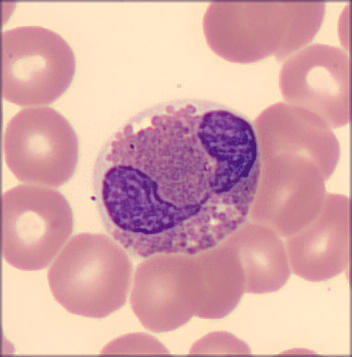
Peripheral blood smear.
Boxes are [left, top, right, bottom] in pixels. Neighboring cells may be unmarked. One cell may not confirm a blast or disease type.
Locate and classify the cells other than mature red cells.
Eosinophil: [93, 95, 263, 257]